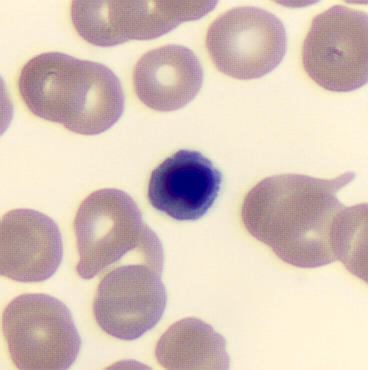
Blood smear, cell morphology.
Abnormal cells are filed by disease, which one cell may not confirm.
This is an erythroblast.